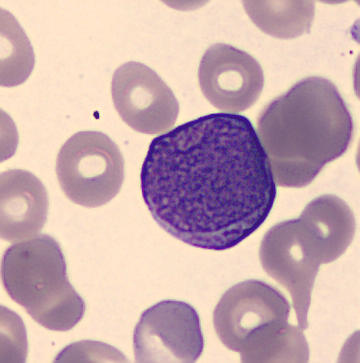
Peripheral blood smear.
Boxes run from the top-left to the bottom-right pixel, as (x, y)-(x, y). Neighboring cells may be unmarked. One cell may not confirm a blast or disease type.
Acute promyelocytic leukemia (AML-M3) cell: (137, 111)-(276, 253)